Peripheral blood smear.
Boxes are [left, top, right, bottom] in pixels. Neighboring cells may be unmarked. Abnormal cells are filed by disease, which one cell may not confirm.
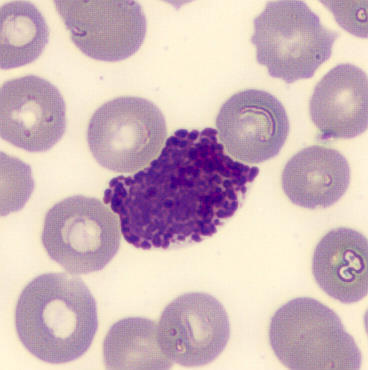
Basophil: [102, 125, 257, 253]